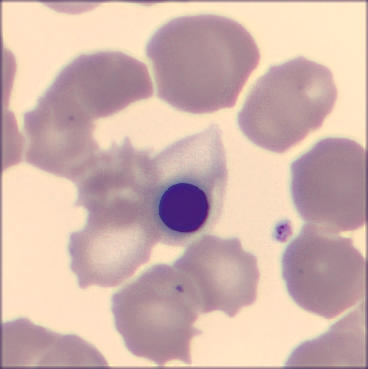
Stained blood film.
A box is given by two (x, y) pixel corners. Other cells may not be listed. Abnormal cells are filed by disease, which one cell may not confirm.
Erythroblast: (149, 123)-(229, 244)